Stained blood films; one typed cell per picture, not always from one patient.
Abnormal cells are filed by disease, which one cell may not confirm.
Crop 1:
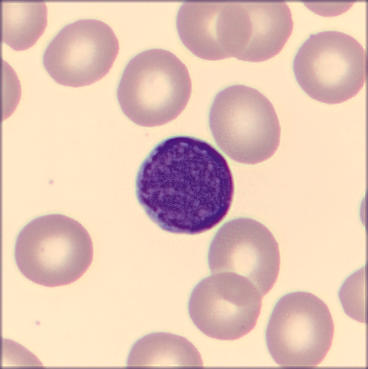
Lymphocyte.
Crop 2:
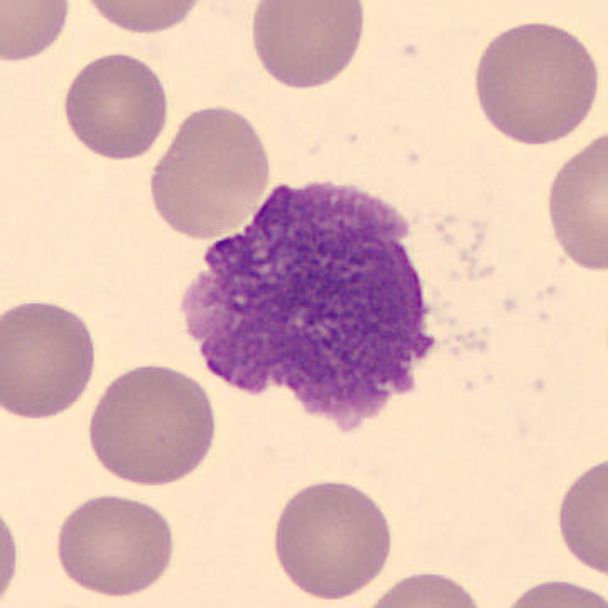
Lysed cell.